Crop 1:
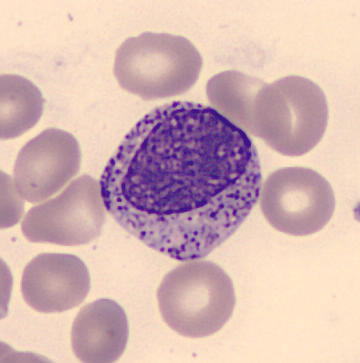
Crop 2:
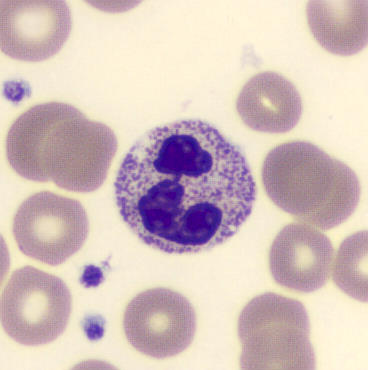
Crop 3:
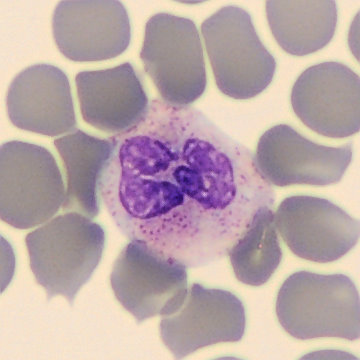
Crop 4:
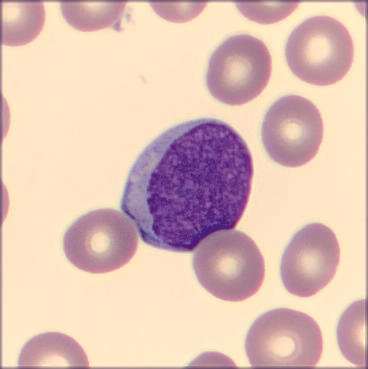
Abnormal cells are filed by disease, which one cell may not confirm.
Cells from blood smears; they may come from different patients.
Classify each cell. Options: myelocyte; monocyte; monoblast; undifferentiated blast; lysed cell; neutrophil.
Crop 1: myelocyte
Crop 2: neutrophil
Crop 3: neutrophil
Crop 4: undifferentiated blast